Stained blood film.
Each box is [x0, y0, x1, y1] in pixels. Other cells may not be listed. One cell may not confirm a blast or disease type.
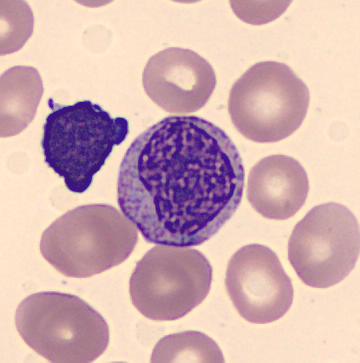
[23, 79, 113, 190]: lymphocyte
[116, 113, 245, 250]: myelocyte